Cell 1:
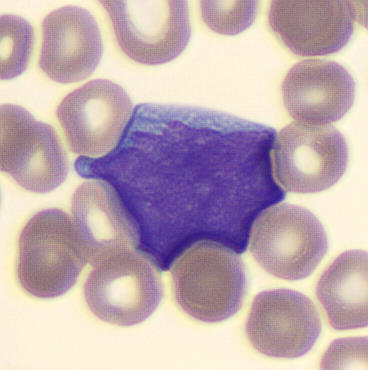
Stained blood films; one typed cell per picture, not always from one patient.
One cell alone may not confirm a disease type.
Undifferentiated blast.
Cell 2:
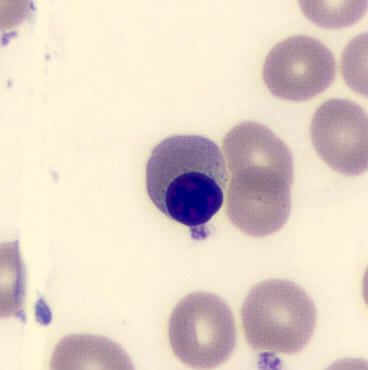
Erythroblast.